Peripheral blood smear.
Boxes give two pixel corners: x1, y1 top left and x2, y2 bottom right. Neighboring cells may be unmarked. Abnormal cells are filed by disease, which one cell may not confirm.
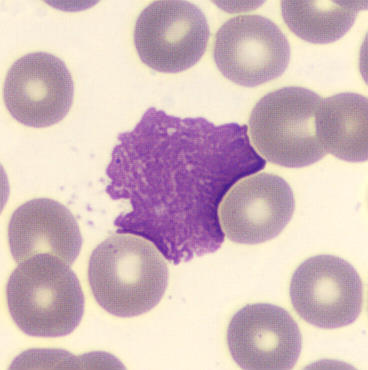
Lysed cell: x1=104 y1=107 x2=265 y2=265